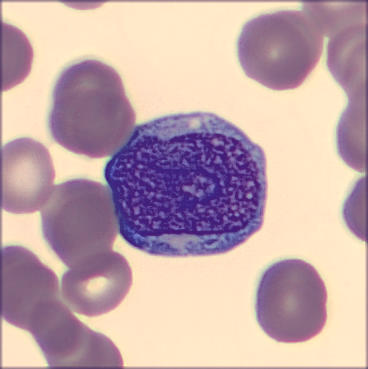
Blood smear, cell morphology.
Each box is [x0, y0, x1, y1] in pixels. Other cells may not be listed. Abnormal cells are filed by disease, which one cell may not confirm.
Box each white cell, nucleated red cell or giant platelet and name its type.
Lymphoblast: [103, 108, 270, 258]